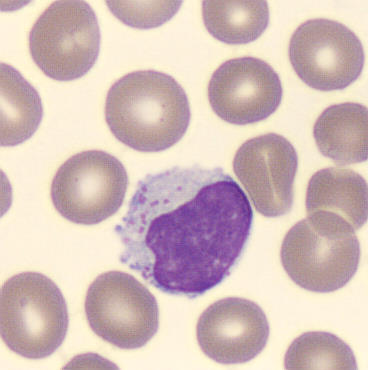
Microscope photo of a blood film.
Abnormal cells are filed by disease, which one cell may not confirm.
Large granular lymphocyte.